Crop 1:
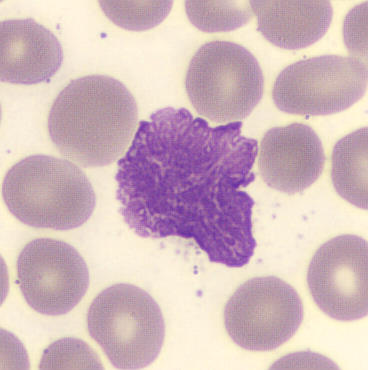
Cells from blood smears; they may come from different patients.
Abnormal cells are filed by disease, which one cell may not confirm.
Lysed cell.
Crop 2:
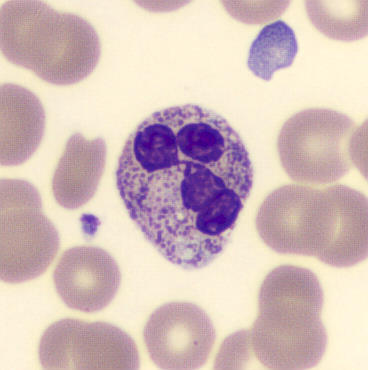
Neutrophil.
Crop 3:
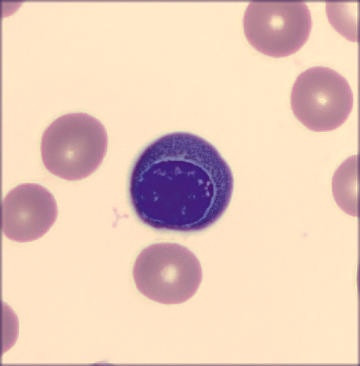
Erythroblast.